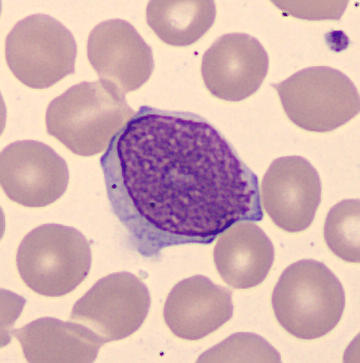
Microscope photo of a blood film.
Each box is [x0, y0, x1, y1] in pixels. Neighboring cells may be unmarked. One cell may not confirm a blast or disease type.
[99, 102, 258, 258]: mantle cell lymphoma cell